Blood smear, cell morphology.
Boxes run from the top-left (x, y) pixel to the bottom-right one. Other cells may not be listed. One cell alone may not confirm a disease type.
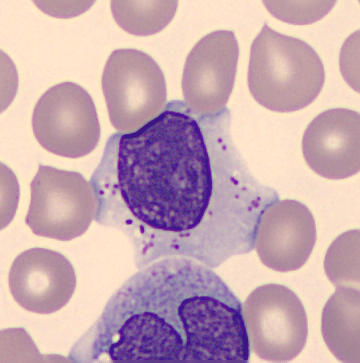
Large granular lymphocyte: (89, 97) to (270, 273)